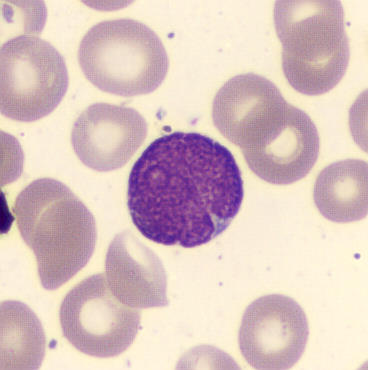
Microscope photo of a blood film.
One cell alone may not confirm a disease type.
Cell type: mantle cell lymphoma cell.